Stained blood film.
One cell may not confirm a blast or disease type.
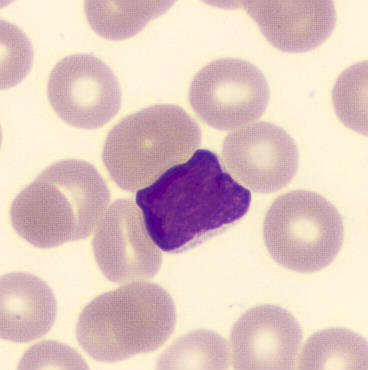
Classified as a follicular lymphoma cell.